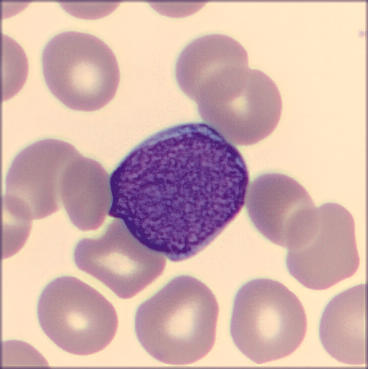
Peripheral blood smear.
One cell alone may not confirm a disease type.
Classified as an undifferentiated blast.